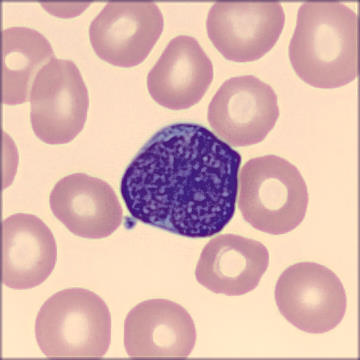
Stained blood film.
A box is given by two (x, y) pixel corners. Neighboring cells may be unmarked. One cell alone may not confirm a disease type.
(119, 120)-(243, 239): undifferentiated blast